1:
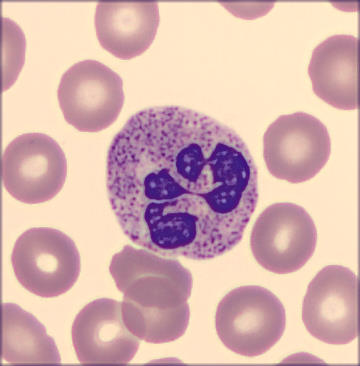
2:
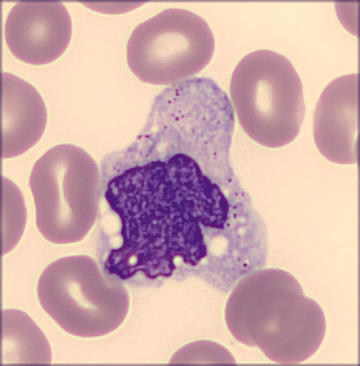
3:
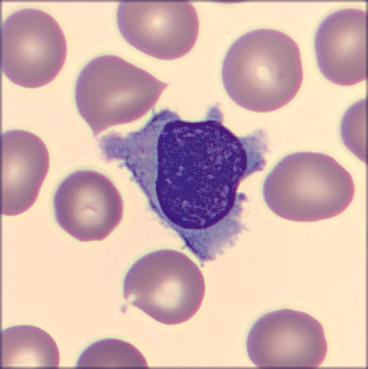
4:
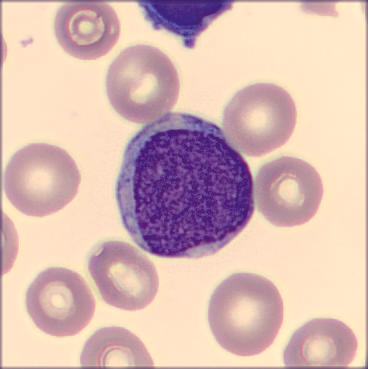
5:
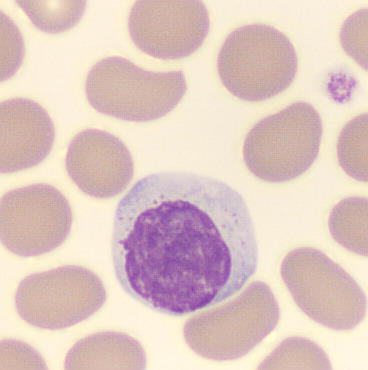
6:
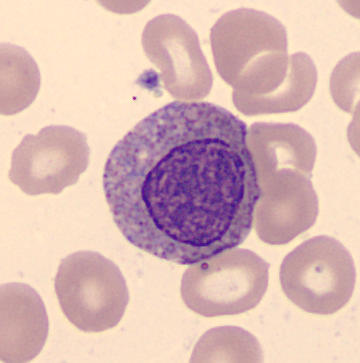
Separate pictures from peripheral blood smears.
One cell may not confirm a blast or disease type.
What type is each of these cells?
1: neutrophil
2: monocyte
3: lymphocyte
4: myeloblast
5: large granular lymphocyte
6: myelocyte